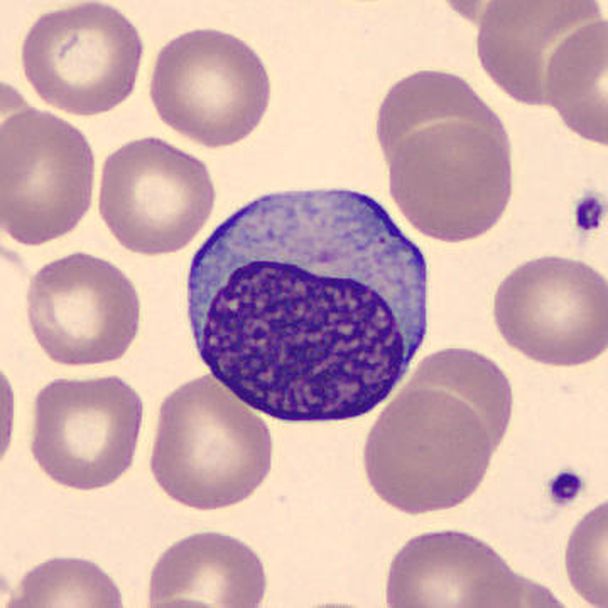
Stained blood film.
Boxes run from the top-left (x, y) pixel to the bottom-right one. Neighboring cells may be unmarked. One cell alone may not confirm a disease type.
Marginal zone lymphoma cell: (184, 187) to (432, 429)